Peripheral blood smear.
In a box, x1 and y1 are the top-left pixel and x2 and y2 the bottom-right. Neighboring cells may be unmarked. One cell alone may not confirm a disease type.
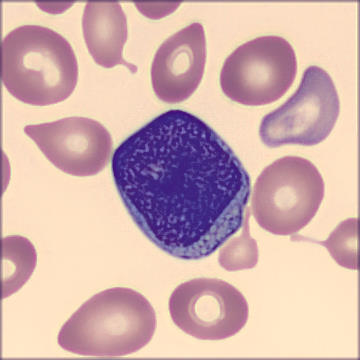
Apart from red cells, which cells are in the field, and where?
Undifferentiated blast: x1=110 y1=108 x2=252 y2=262